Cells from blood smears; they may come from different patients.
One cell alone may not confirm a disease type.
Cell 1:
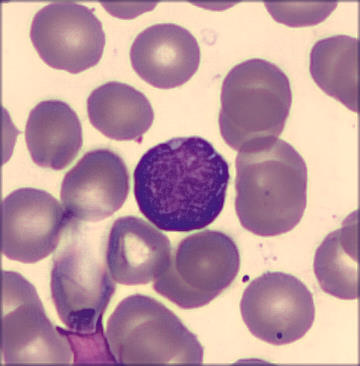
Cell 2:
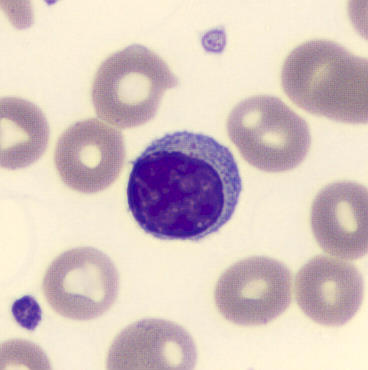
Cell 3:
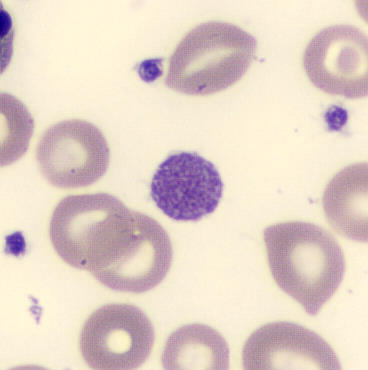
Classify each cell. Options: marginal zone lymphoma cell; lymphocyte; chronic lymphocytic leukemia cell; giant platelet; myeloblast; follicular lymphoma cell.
Cell 1: follicular lymphoma cell
Cell 2: lymphocyte
Cell 3: giant platelet